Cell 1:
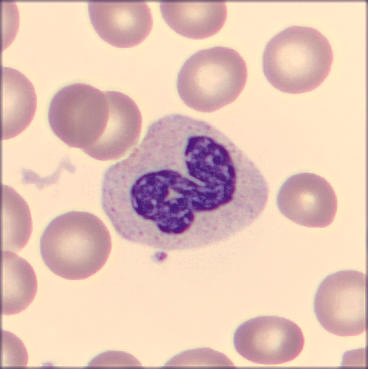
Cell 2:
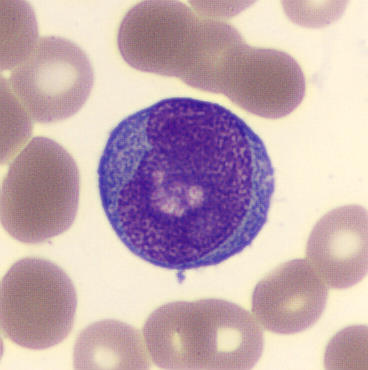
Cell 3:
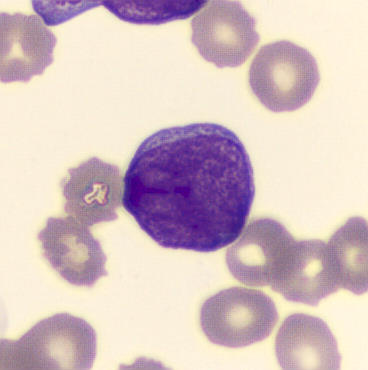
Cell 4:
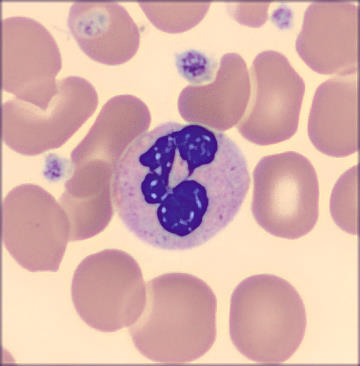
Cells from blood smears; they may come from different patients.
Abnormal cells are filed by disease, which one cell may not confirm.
Cell 1: neutrophil
Cell 2: monoblast
Cell 3: acute promyelocytic leukemia (AML-M3) cell
Cell 4: neutrophil